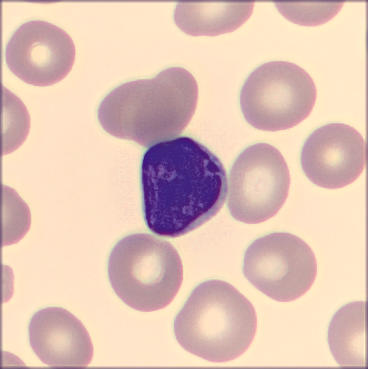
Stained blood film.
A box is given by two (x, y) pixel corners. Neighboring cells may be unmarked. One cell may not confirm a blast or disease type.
Chronic lymphocytic leukemia cell: (137, 135)-(226, 237)